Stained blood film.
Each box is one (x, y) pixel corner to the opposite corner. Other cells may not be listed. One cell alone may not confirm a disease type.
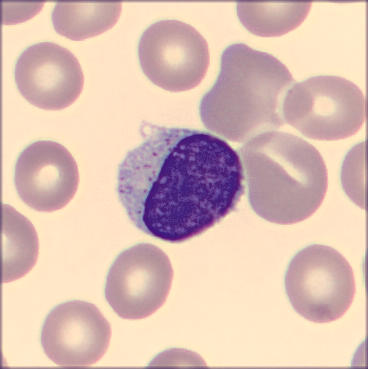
(114, 123) to (244, 243): large granular lymphocyte